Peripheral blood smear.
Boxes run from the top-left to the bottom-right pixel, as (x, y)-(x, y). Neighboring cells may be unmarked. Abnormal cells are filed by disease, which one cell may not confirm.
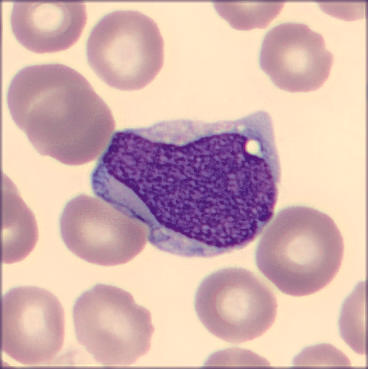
Myeloblast: (87, 113)-(282, 260)